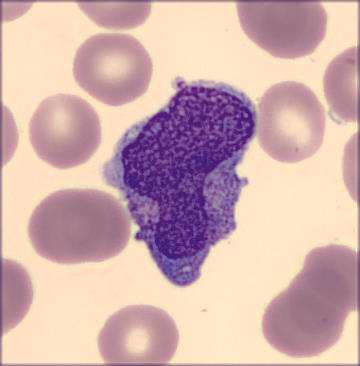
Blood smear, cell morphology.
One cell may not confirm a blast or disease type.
This is an acute promyelocytic leukemia (AML-M3) cell.